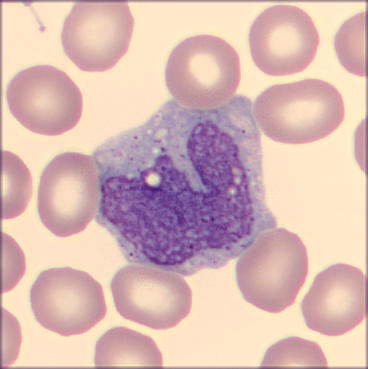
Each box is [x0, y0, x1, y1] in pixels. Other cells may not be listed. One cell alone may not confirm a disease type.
Blood smear, cell morphology.
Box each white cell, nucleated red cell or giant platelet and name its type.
Monocyte: [90, 95, 276, 278]